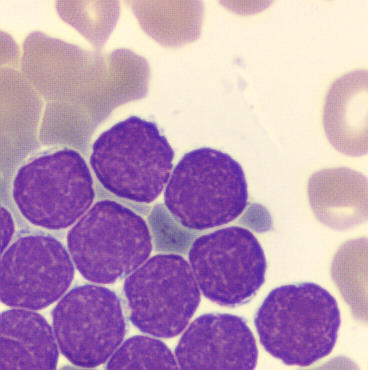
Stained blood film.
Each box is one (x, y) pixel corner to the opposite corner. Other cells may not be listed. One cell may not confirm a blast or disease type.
Follicular lymphoma cell: (11, 147) to (94, 231)
Follicular lymphoma cell: (68, 201) to (150, 283)
Follicular lymphoma cell: (89, 116) to (173, 203)
Follicular lymphoma cell: (124, 253) to (200, 337)
Follicular lymphoma cell: (150, 201) to (189, 254)
Follicular lymphoma cell: (164, 145) to (250, 232)
Follicular lymphoma cell: (188, 227) to (267, 306)
7 cells are marked: follicular lymphoma cell (7).